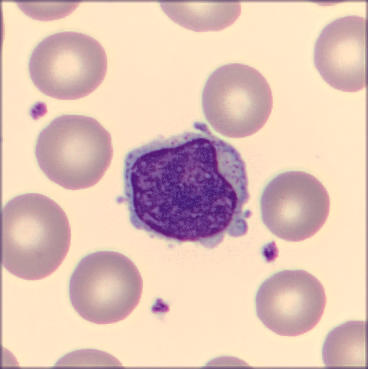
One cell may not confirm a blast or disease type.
Stained blood film.
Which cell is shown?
Large granular lymphocyte.